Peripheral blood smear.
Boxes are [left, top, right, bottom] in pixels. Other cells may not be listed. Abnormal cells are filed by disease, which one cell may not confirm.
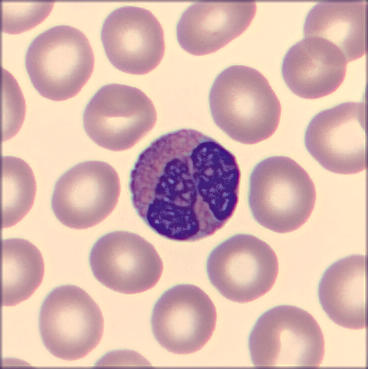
Eosinophil: [128, 126, 241, 241]